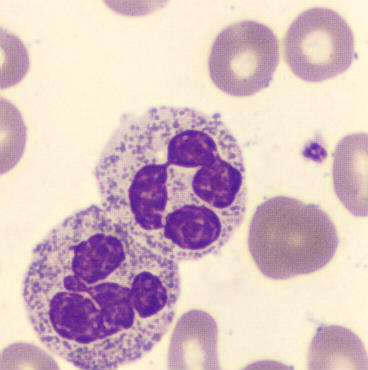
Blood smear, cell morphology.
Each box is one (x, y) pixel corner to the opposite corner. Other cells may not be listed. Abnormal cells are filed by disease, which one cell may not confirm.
Neutrophil: (18, 203) to (183, 370)
Neutrophil: (92, 103) to (250, 264)